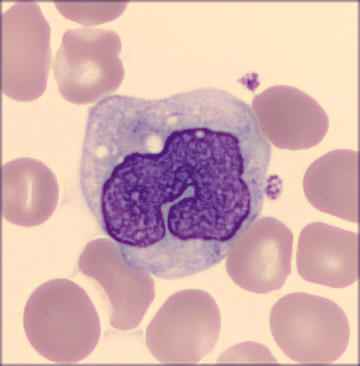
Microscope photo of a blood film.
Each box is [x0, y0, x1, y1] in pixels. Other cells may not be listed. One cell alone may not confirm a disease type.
Monocyte: [78, 86, 268, 282]